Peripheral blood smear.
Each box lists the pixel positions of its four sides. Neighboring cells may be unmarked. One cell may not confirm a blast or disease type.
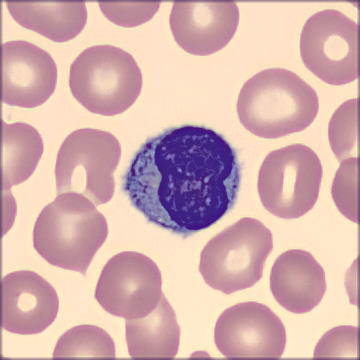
Large granular lymphocyte: left=122, top=121, right=242, bottom=237